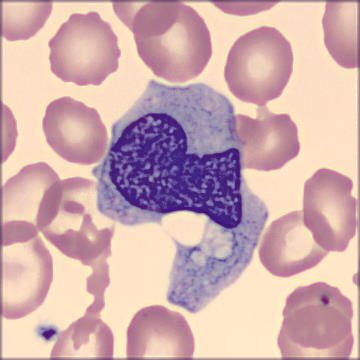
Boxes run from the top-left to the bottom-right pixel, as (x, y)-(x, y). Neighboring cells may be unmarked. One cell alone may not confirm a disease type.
Microscope photo of a blood film.
(98, 80)-(267, 313): monocyte